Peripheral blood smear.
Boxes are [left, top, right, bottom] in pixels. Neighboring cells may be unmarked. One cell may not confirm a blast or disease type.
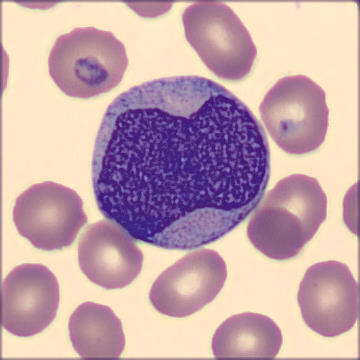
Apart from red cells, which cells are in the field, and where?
Acute promyelocytic leukemia (AML-M3) cell: [88, 74, 268, 252]